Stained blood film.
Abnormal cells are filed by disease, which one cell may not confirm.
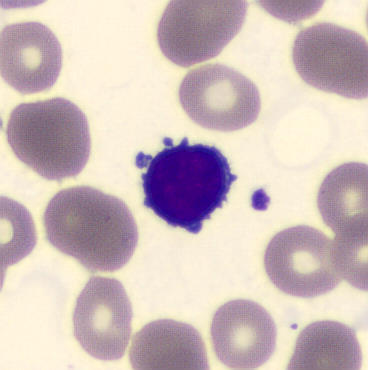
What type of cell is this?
Lymphocyte.